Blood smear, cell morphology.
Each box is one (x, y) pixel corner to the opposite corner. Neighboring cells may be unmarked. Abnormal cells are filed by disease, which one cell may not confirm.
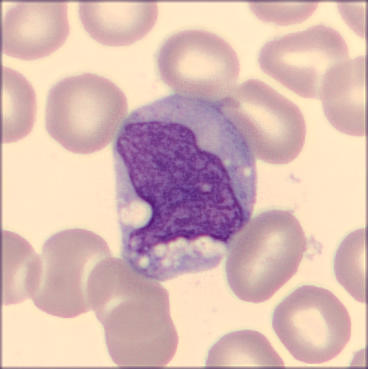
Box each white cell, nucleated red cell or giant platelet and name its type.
Monocyte: (110, 94) to (257, 280)